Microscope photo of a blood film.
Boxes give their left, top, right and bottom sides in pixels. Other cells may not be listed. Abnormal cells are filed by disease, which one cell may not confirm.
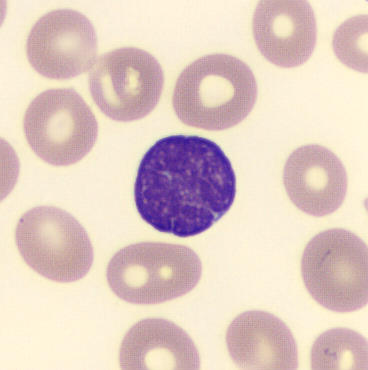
left=131, top=132, right=239, bottom=240: mantle cell lymphoma cell